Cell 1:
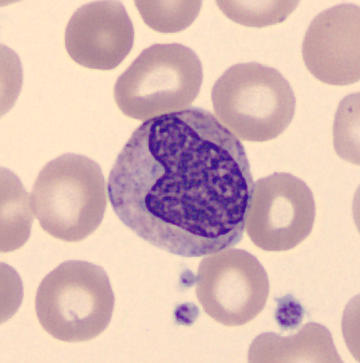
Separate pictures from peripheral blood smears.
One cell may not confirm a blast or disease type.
Metamyelocyte.
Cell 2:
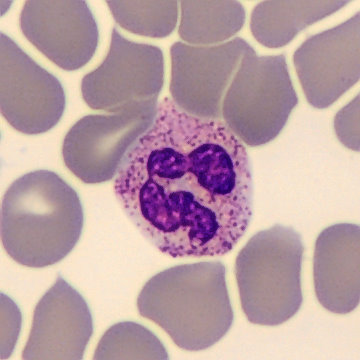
Neutrophil.
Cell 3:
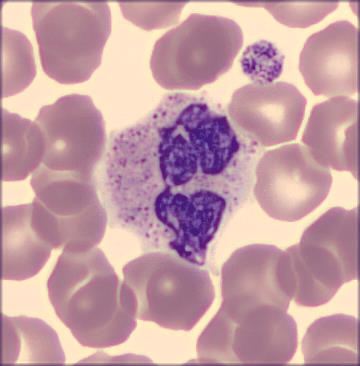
Neutrophil.
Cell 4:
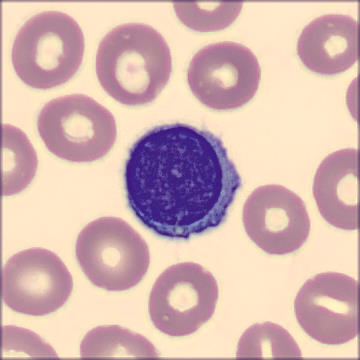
Mantle cell lymphoma cell.
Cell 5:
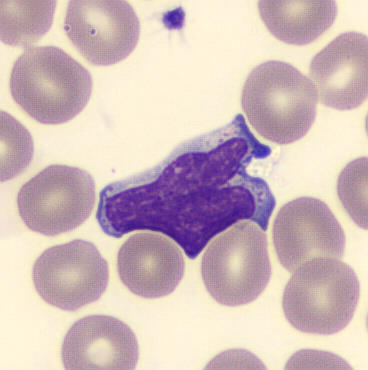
Hyperbasophilic/activated lymphocyte.
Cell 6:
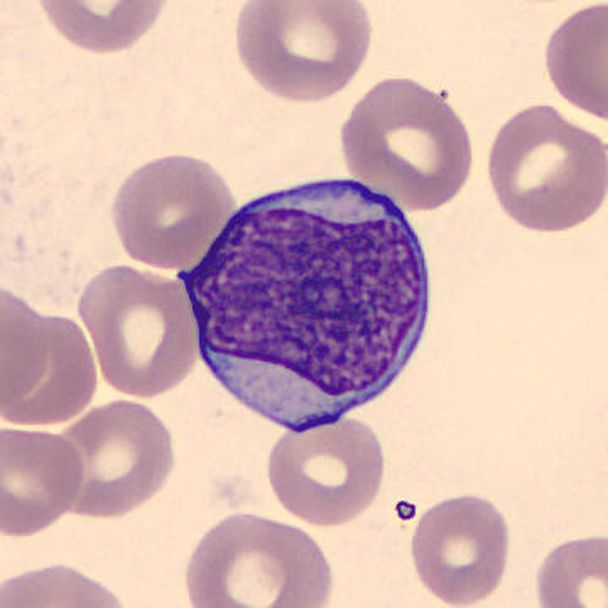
Monoblast.
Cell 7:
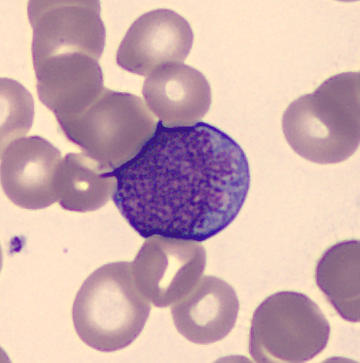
Lymphoblast.
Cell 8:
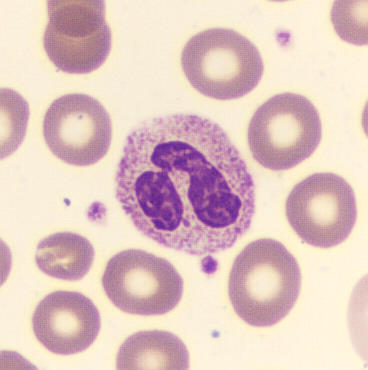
Neutrophil.